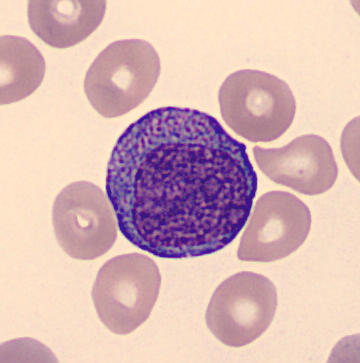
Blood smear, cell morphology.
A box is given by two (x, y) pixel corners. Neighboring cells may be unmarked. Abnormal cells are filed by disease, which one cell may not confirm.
Hyperbasophilic/activated lymphocyte: (103, 105)-(258, 260)